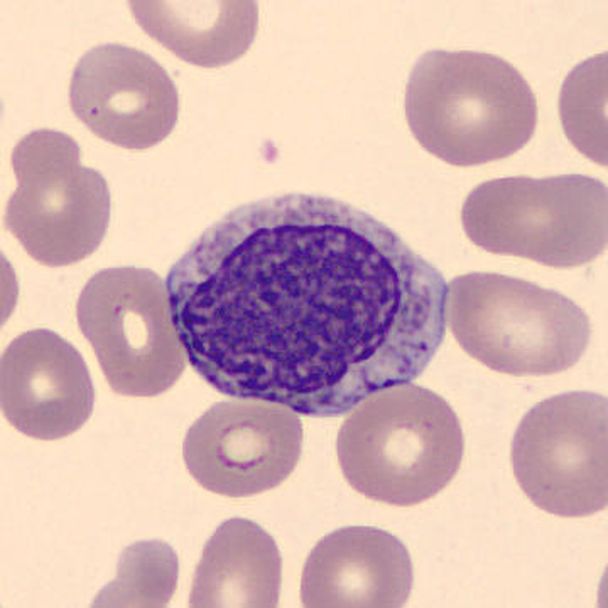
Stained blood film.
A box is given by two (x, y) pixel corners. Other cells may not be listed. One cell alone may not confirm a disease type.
Myelocyte: (162, 189)-(448, 422)